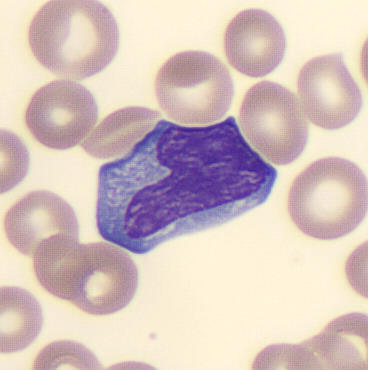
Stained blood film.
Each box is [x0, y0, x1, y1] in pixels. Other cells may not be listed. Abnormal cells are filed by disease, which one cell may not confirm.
[92, 114, 281, 259]: hyperbasophilic/activated lymphocyte